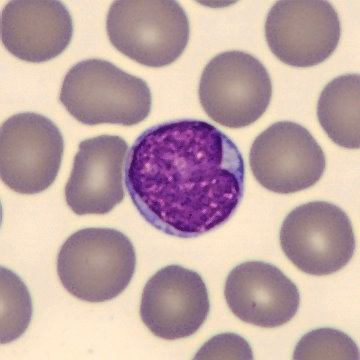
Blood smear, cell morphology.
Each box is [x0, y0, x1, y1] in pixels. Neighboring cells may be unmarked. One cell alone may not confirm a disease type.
Follicular lymphoma cell: [123, 115, 247, 241]